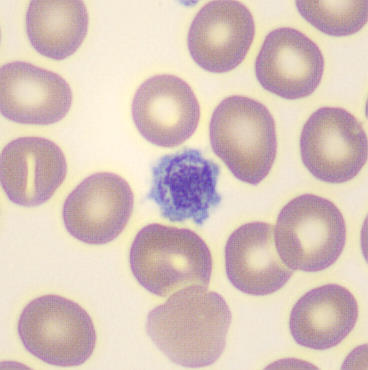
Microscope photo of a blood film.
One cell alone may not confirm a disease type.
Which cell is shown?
This is a giant platelet.